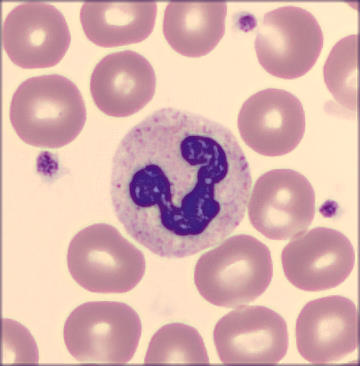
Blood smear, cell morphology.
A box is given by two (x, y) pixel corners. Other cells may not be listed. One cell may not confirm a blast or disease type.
(109, 105)-(251, 257): neutrophil